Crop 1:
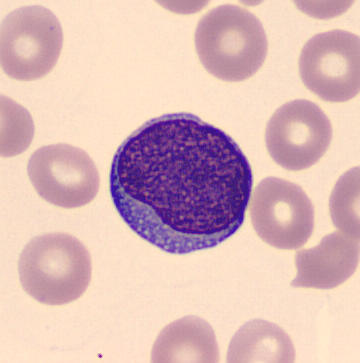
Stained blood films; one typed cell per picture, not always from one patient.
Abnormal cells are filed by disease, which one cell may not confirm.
Lymphoblast.
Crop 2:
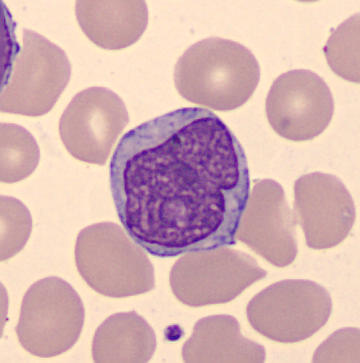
Mantle cell lymphoma cell.
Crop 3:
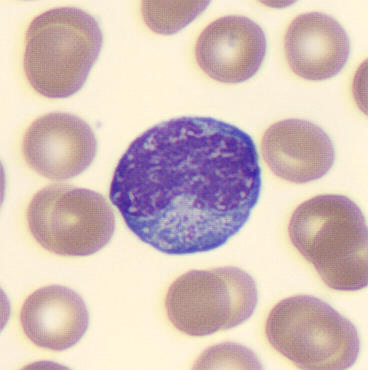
Hyperbasophilic/activated lymphocyte.
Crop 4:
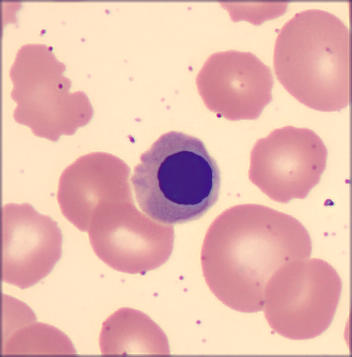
Erythroblast.